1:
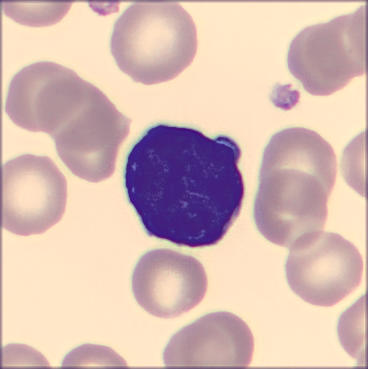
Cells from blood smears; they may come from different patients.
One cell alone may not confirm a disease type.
Sézary cell.
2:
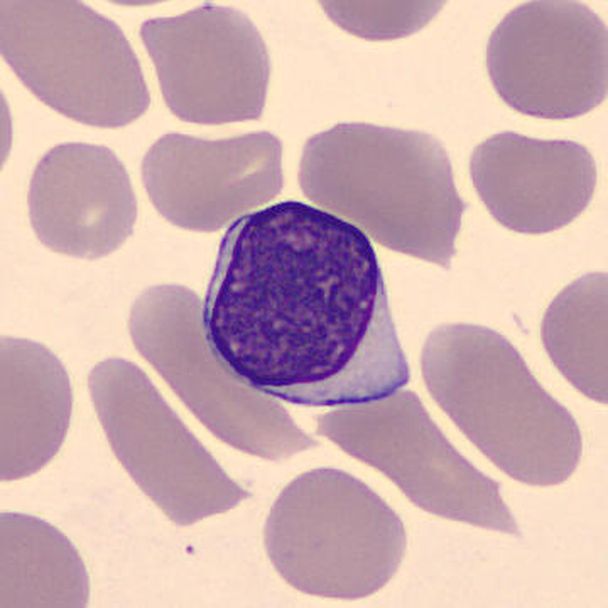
Marginal zone lymphoma cell.
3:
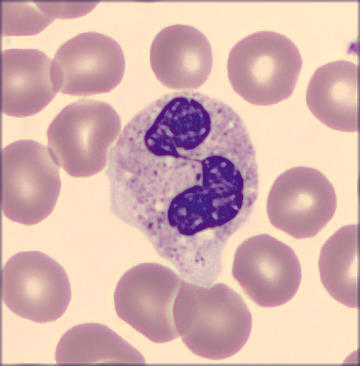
Neutrophil.
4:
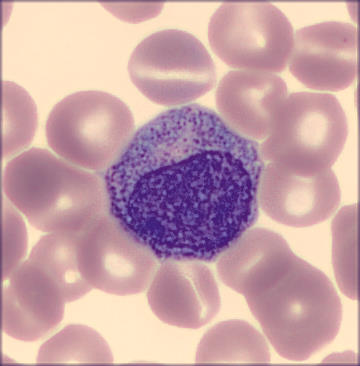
Myelocyte.